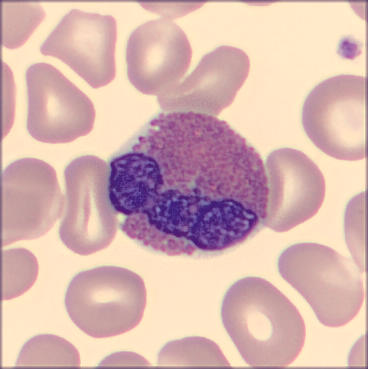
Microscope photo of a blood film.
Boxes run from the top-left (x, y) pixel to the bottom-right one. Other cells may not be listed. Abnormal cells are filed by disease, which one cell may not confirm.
(105, 108) to (269, 258): eosinophil